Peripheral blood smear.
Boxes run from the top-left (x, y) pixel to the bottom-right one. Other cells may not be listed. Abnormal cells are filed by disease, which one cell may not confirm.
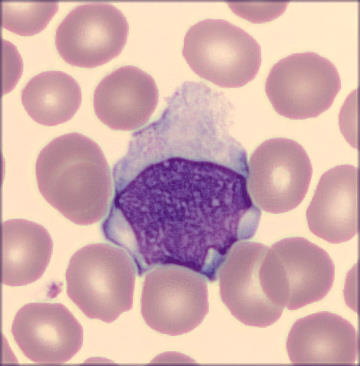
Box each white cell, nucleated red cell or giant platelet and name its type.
Hyperbasophilic/activated lymphocyte: (103, 89) to (258, 283)